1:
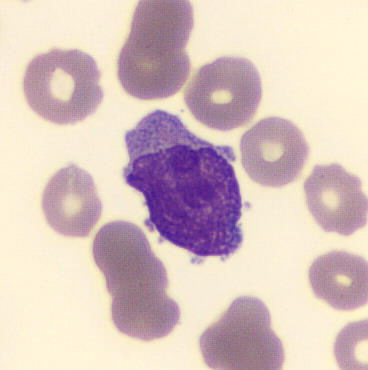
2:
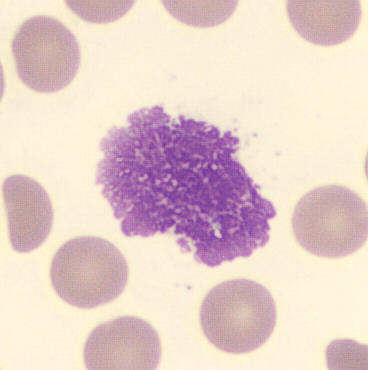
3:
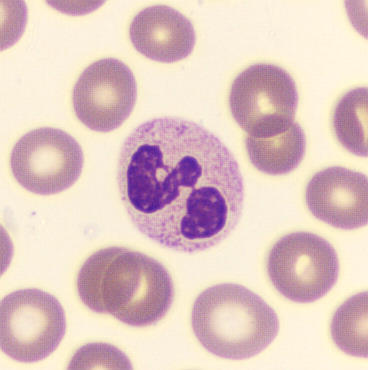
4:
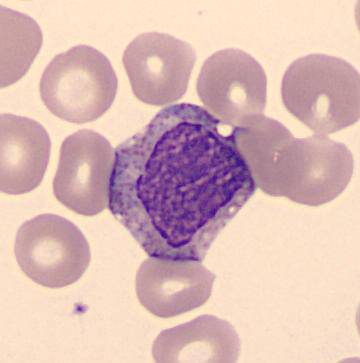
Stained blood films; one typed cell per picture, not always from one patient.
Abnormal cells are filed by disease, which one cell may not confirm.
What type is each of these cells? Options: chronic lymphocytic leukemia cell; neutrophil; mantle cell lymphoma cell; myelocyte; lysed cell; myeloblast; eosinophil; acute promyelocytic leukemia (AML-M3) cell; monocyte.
1: acute promyelocytic leukemia (AML-M3) cell
2: lysed cell
3: neutrophil
4: myelocyte